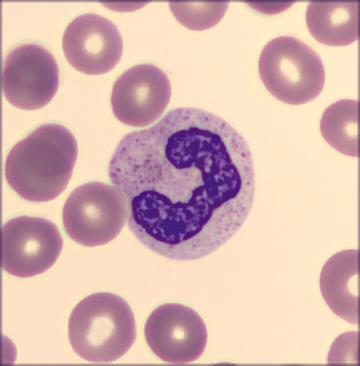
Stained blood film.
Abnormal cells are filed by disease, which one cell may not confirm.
Neutrophil.